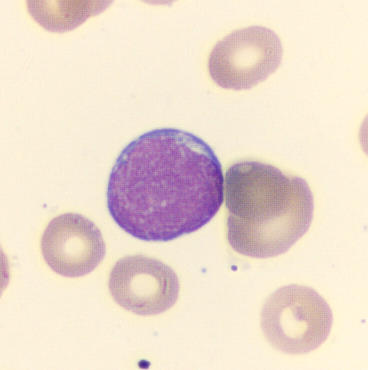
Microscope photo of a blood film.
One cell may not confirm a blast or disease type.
This is a lymphoblast.